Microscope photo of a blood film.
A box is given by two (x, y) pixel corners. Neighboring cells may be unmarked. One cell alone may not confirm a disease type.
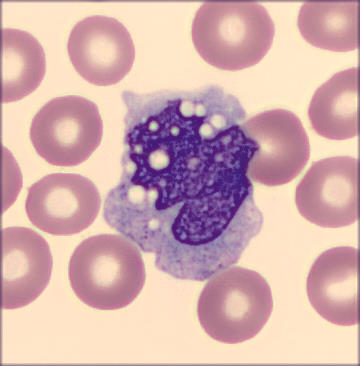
(103, 84)-(262, 284): monocyte